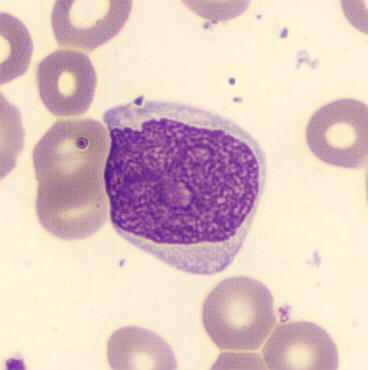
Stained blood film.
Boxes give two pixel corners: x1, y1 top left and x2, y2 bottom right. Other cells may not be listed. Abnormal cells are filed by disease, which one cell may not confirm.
Myeloblast: x1=99 y1=97 x2=269 y2=277